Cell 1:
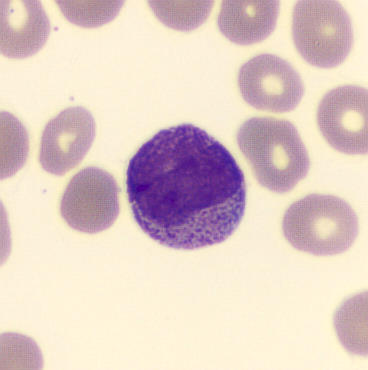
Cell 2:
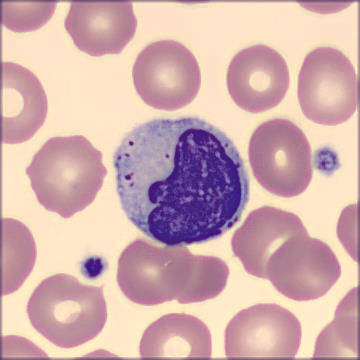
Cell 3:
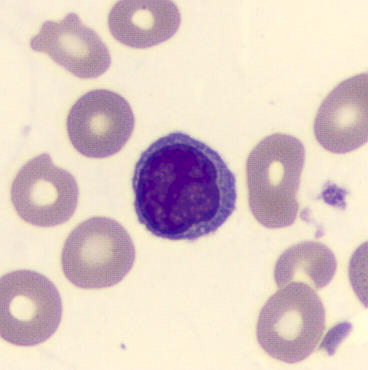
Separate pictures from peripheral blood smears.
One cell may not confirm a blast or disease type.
Cell 1: acute promyelocytic leukemia (AML-M3) cell
Cell 2: large granular lymphocyte
Cell 3: lymphocyte